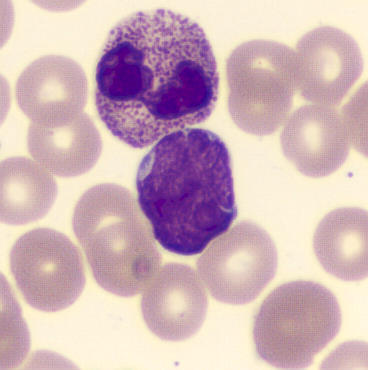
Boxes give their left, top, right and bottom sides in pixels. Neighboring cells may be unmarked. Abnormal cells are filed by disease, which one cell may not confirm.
Microscope photo of a blood film.
Neutrophil: left=90, top=0, right=218, bottom=125
Follicular lymphoma cell: left=133, top=125, right=240, bottom=255